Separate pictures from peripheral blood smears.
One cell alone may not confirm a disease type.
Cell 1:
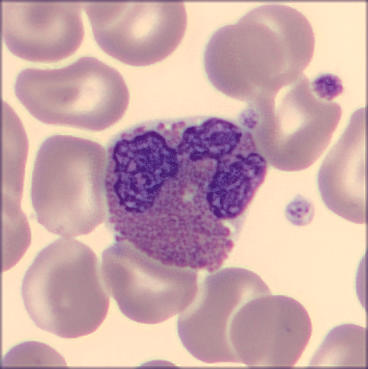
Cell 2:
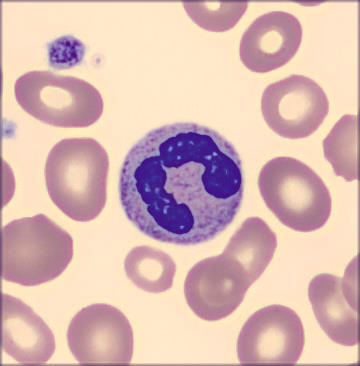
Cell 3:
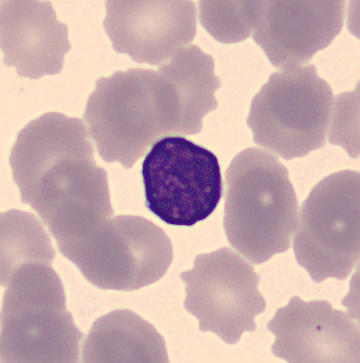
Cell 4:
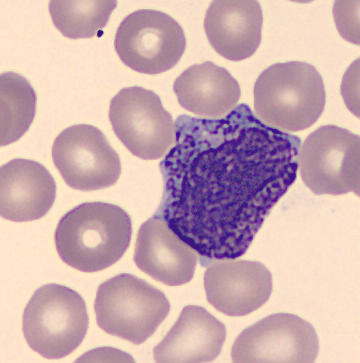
Cell 1: eosinophil
Cell 2: neutrophil
Cell 3: follicular lymphoma cell
Cell 4: promyelocyte